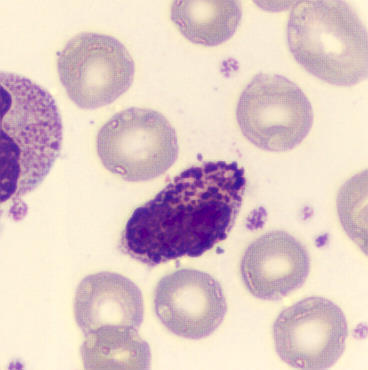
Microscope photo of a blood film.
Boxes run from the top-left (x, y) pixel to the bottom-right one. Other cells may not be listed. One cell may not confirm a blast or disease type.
Basophil: (116, 156) to (250, 267)